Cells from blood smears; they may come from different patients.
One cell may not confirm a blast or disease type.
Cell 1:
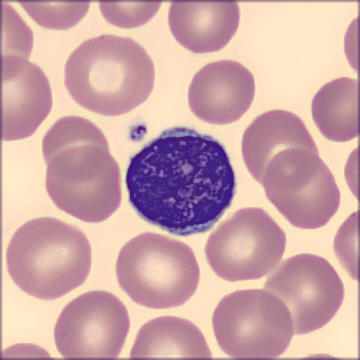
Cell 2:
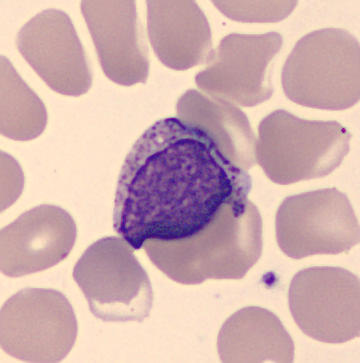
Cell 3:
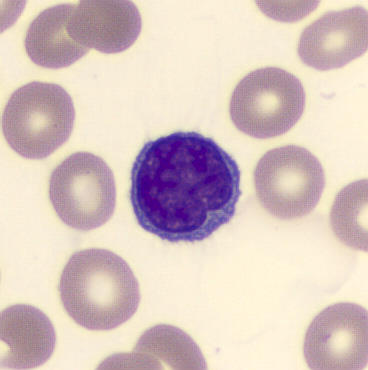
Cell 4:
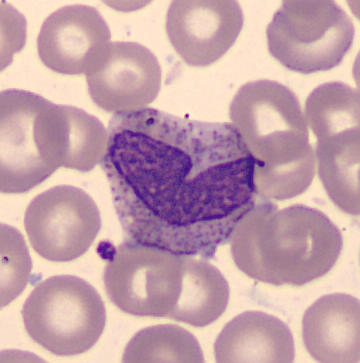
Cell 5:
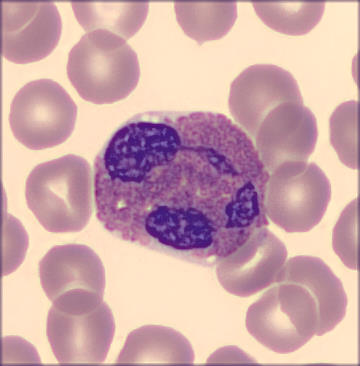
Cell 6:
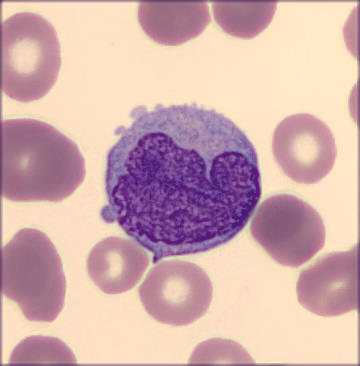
Cell 1: chronic lymphocytic leukemia cell
Cell 2: myelocyte
Cell 3: lymphocyte
Cell 4: metamyelocyte
Cell 5: eosinophil
Cell 6: monocyte